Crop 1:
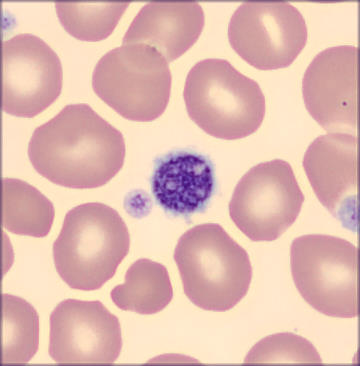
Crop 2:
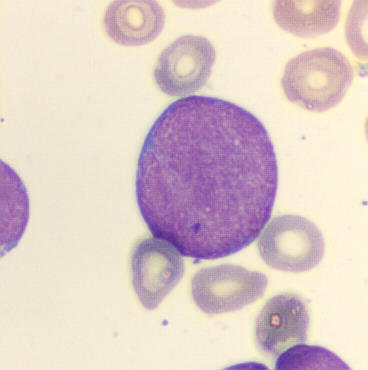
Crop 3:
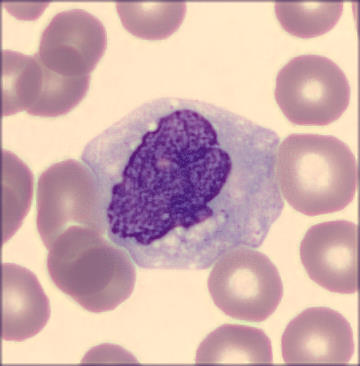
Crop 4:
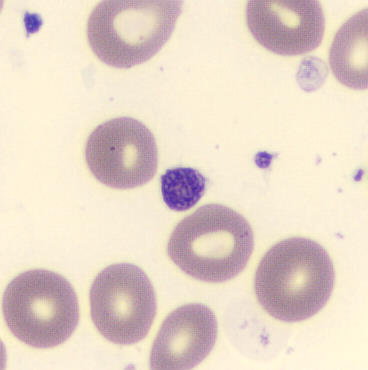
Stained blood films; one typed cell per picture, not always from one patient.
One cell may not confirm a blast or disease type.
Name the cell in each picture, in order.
Crop 1: giant platelet
Crop 2: lymphoblast
Crop 3: monocyte
Crop 4: giant platelet